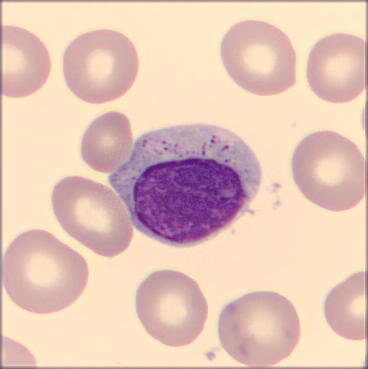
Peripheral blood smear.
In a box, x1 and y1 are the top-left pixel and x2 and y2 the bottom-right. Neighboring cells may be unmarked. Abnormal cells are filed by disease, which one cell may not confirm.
Large granular lymphocyte: x1=111 y1=121 x2=261 y2=248